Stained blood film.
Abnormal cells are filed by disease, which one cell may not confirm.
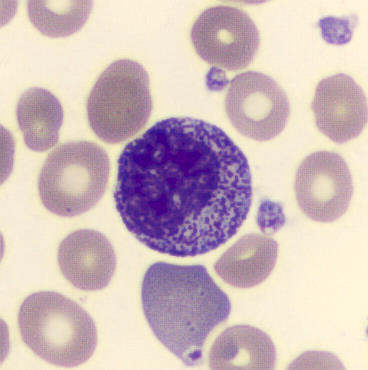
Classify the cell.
Myelocyte.